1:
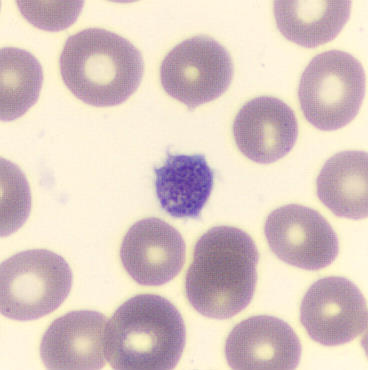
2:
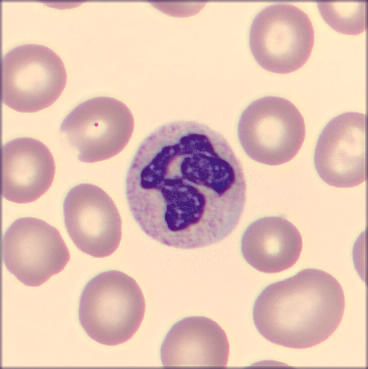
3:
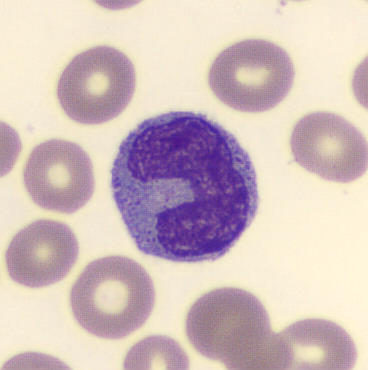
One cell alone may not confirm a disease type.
Cells from blood smears; they may come from different patients.
1: giant platelet
2: neutrophil
3: monocyte